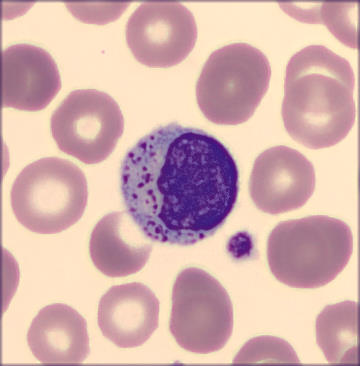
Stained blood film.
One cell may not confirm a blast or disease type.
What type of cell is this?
Large granular lymphocyte.